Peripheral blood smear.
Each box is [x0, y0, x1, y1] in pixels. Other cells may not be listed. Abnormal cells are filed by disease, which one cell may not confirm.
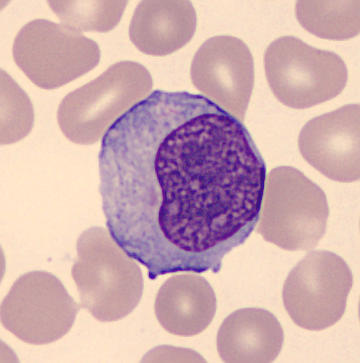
Hyperbasophilic/activated lymphocyte: [97, 87, 265, 279]